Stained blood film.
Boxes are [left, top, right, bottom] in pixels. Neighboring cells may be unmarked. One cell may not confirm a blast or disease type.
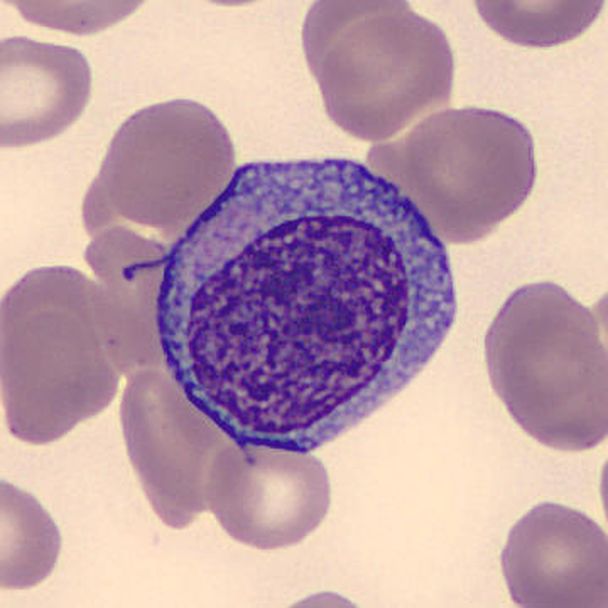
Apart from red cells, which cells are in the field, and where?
Monoblast: [154, 154, 460, 457]